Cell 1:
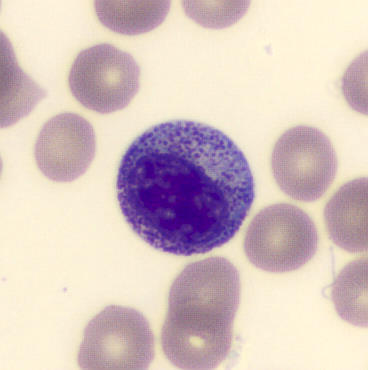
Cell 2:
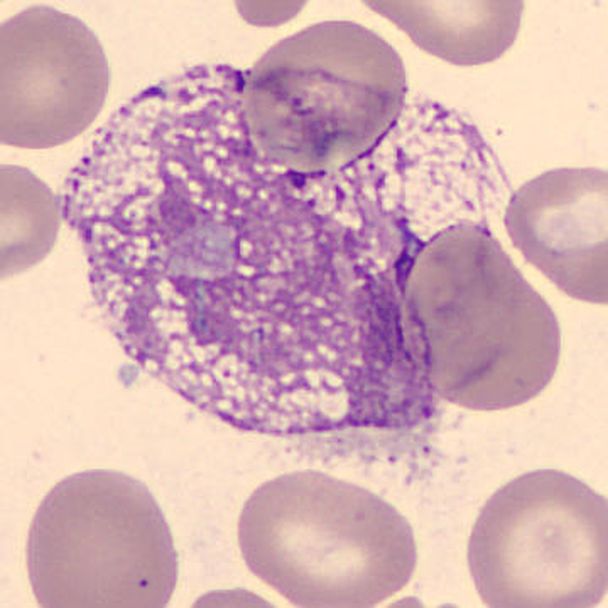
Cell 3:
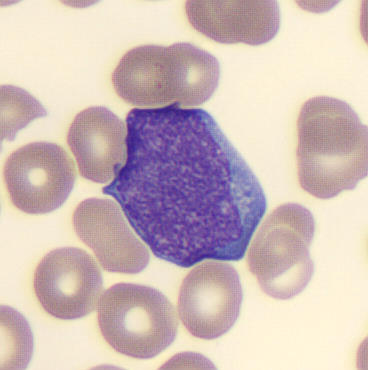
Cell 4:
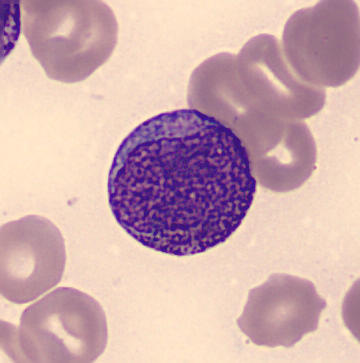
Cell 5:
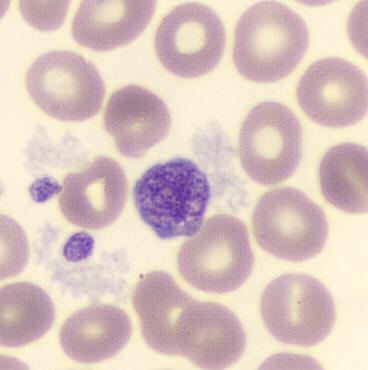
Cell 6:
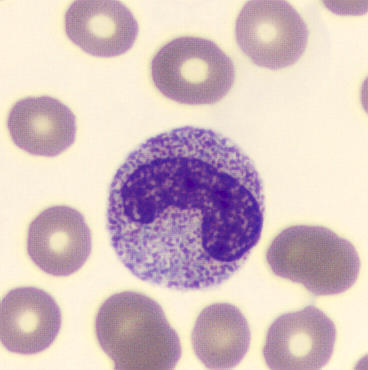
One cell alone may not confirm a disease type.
Stained blood films; one typed cell per picture, not always from one patient.
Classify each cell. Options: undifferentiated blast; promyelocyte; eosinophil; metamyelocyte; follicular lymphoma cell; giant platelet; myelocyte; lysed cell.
Cell 1: promyelocyte
Cell 2: lysed cell
Cell 3: undifferentiated blast
Cell 4: promyelocyte
Cell 5: giant platelet
Cell 6: metamyelocyte